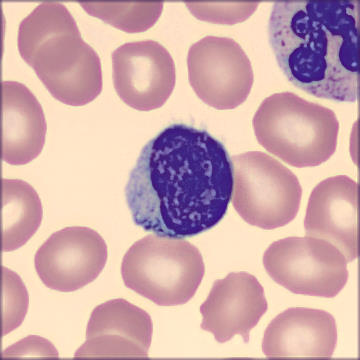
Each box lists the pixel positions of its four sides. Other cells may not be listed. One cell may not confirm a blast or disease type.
Blood smear, cell morphology.
left=125, top=121, right=234, bottom=239: chronic lymphocytic leukemia cell